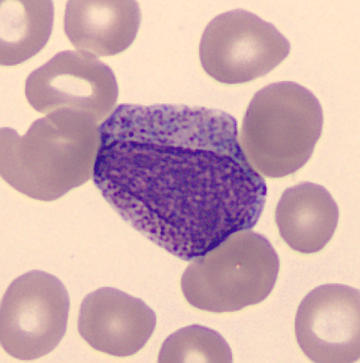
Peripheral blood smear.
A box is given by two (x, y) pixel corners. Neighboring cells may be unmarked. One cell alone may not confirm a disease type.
(92, 98)-(265, 261): promyelocyte